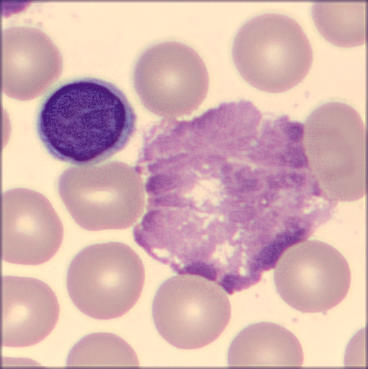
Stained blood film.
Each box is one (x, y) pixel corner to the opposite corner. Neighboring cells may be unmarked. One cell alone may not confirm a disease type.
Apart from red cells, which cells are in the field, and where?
Marginal zone lymphoma cell: (37, 73) to (134, 165)
Lysed cell: (132, 98) to (327, 295)